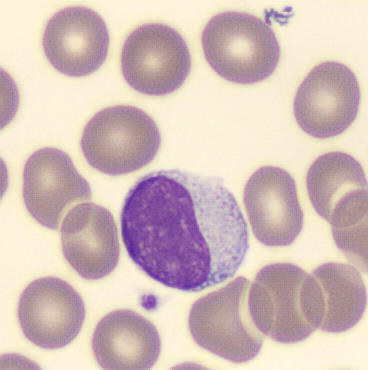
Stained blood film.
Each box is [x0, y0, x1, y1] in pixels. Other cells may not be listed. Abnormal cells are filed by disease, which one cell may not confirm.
Large granular lymphocyte: [114, 163, 251, 295]